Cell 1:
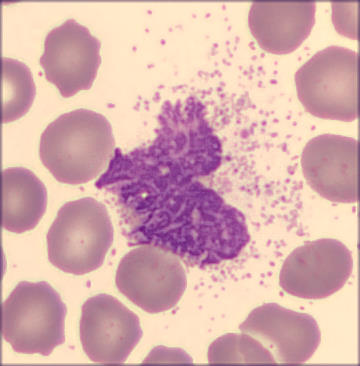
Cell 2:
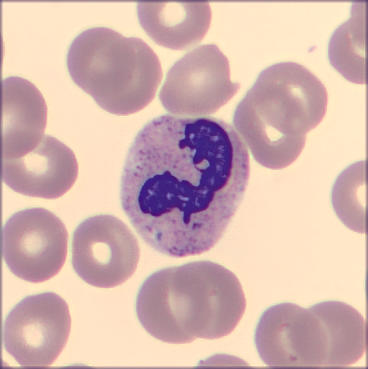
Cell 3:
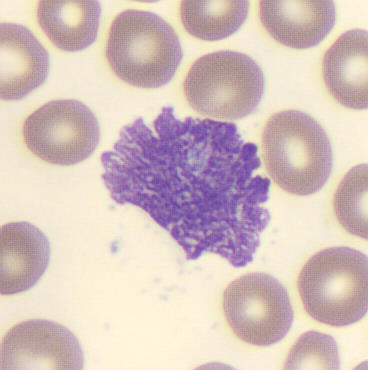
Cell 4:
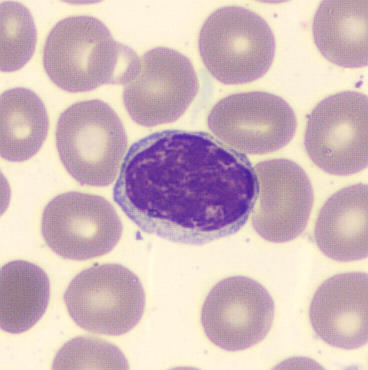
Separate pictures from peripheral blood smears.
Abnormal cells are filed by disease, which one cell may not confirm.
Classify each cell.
Cell 1: lysed cell
Cell 2: neutrophil
Cell 3: lysed cell
Cell 4: chronic lymphocytic leukemia cell